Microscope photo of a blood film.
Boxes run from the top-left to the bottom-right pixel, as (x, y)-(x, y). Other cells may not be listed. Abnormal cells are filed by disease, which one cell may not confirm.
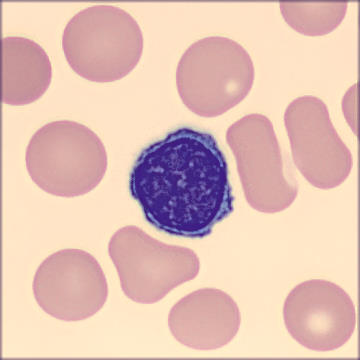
(127, 123)-(235, 240): chronic lymphocytic leukemia cell